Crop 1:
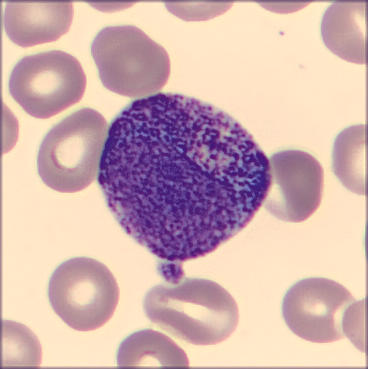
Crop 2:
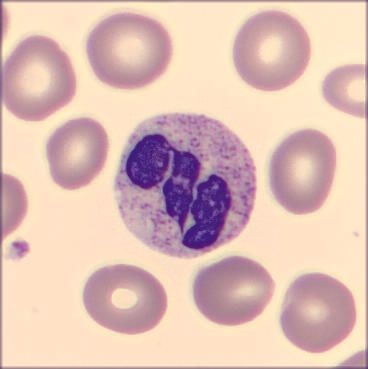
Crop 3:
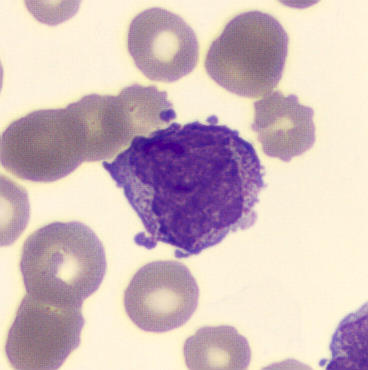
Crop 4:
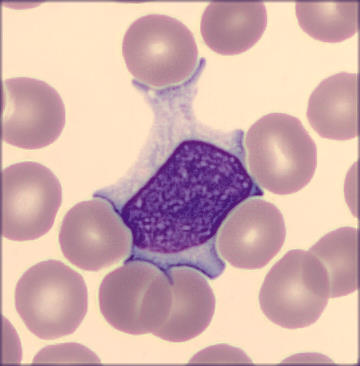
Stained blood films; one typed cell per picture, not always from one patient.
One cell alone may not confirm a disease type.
Crop 1: promyelocyte
Crop 2: neutrophil
Crop 3: acute promyelocytic leukemia (AML-M3) cell
Crop 4: hyperbasophilic/activated lymphocyte